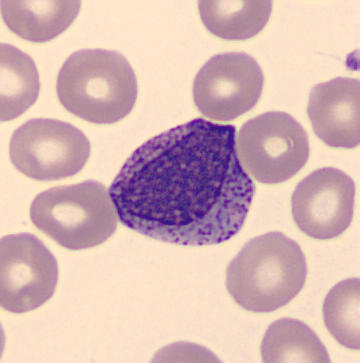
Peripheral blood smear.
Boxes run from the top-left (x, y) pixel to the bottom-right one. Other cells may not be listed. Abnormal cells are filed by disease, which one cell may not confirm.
(108, 116) to (256, 248): myelocyte